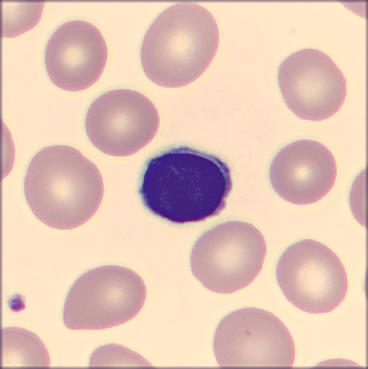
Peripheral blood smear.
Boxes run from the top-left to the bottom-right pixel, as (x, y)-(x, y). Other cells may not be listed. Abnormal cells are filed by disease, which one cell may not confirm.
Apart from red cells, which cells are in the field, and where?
Chronic lymphocytic leukemia cell: (136, 143)-(232, 224)